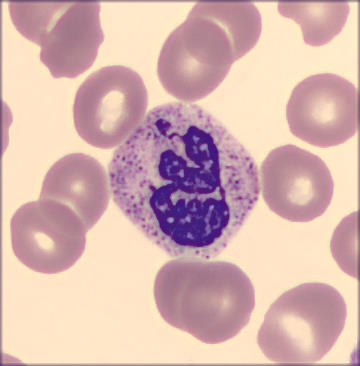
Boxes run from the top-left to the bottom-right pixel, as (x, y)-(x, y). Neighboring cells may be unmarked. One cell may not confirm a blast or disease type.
Stained blood film.
Neutrophil: (107, 101)-(260, 261)